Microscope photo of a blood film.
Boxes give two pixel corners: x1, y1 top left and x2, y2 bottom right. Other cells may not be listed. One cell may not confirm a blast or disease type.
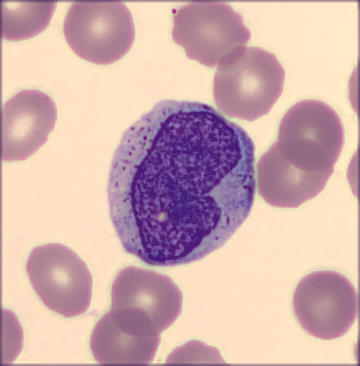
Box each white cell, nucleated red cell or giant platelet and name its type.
Monocyte: x1=105 y1=99 x2=256 y2=268